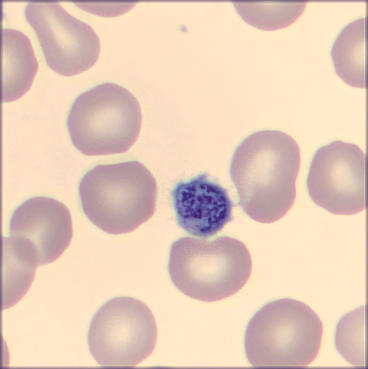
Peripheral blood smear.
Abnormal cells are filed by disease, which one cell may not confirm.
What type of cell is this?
Giant platelet.